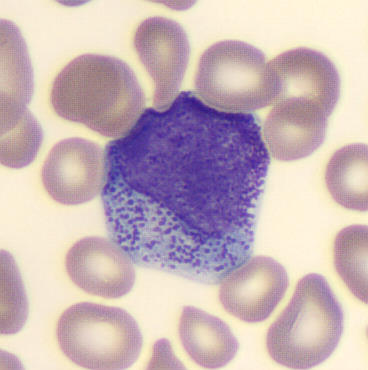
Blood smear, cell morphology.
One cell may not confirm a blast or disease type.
Promyelocyte.